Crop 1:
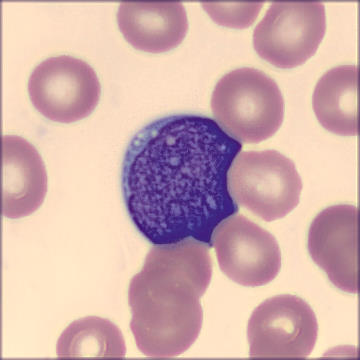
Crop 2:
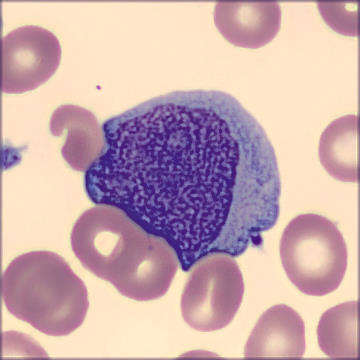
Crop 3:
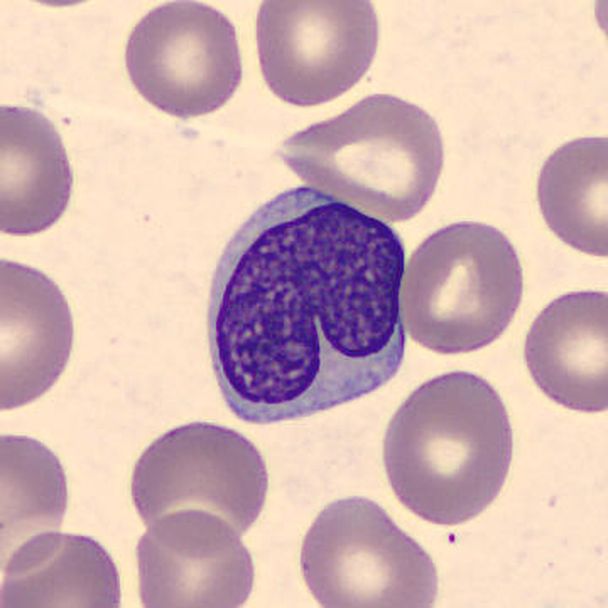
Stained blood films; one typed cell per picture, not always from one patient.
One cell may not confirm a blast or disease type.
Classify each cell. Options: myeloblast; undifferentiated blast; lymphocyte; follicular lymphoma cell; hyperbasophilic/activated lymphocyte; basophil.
Crop 1: undifferentiated blast
Crop 2: myeloblast
Crop 3: lymphocyte